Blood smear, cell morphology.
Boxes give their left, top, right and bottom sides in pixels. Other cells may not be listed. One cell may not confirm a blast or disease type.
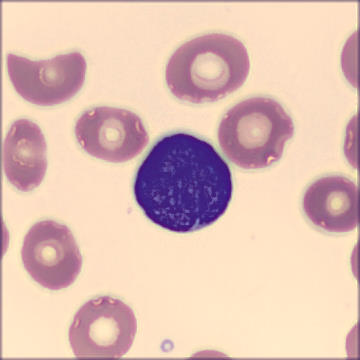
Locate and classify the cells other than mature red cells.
Lymphoblast: left=132, top=129, right=234, bottom=234